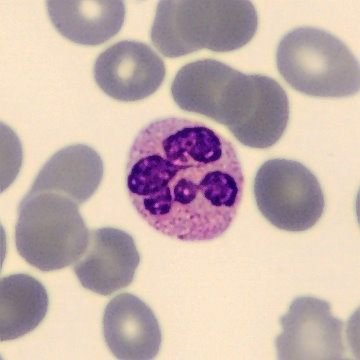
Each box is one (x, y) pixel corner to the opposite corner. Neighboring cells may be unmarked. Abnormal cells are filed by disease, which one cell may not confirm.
Stained blood film.
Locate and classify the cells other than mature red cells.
Neutrophil: (123, 114) to (246, 245)